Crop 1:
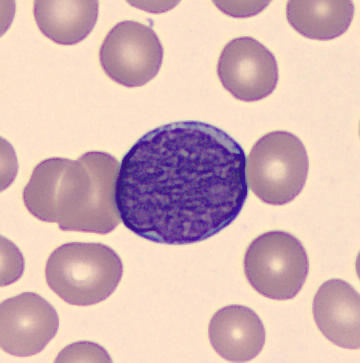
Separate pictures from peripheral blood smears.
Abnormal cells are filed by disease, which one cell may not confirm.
Lymphoblast.
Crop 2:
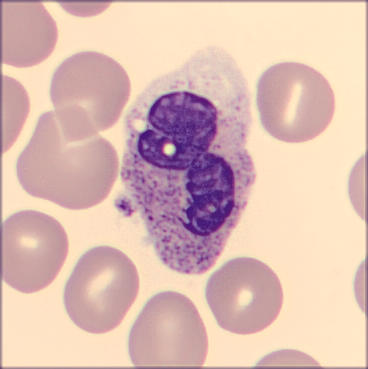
Neutrophil.
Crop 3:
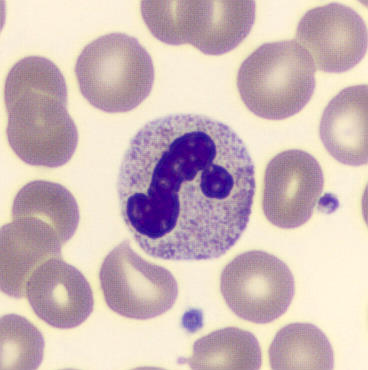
Neutrophil.